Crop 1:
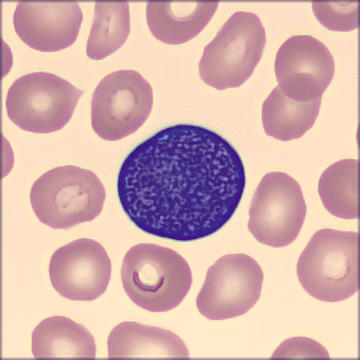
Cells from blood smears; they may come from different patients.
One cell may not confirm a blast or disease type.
Lymphoblast.
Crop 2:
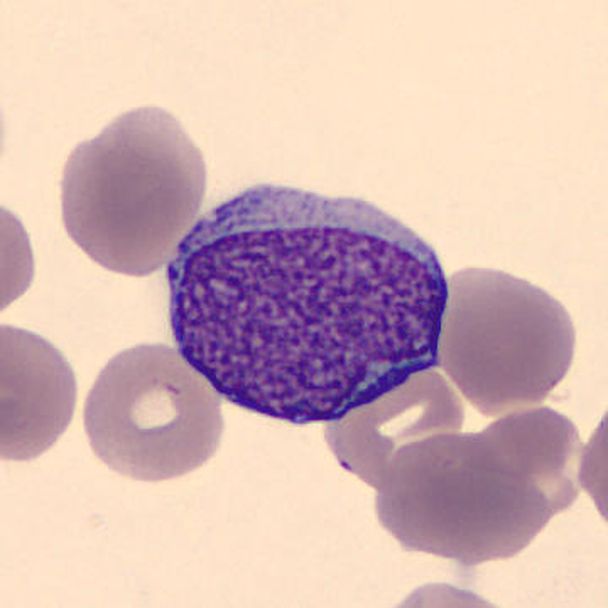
Myeloblast.
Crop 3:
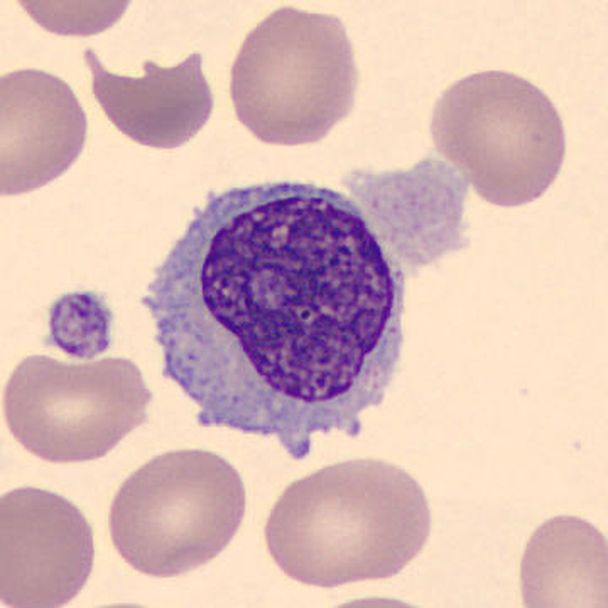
Large granular lymphocyte.